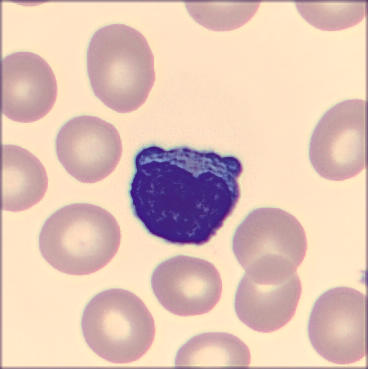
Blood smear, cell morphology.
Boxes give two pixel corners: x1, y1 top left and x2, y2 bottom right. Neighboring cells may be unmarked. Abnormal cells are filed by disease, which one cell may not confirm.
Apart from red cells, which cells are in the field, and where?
Chronic lymphocytic leukemia cell: x1=127 y1=140 x2=242 y2=246